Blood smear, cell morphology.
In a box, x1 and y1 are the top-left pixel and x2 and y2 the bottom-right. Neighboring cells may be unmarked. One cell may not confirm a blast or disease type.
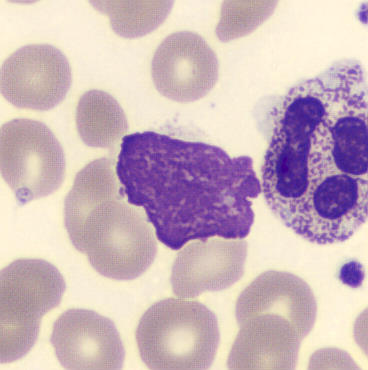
x1=115 y1=121 x2=260 y2=251: lysed cell
x1=258 y1=53 x2=368 y2=236: neutrophil